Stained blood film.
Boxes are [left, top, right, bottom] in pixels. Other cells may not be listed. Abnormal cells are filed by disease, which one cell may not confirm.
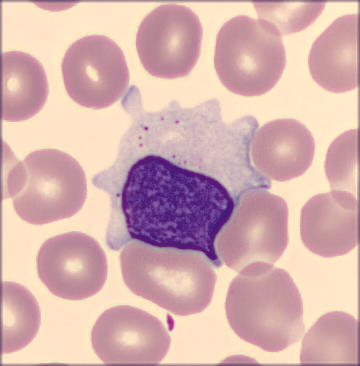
[95, 99, 264, 265]: large granular lymphocyte